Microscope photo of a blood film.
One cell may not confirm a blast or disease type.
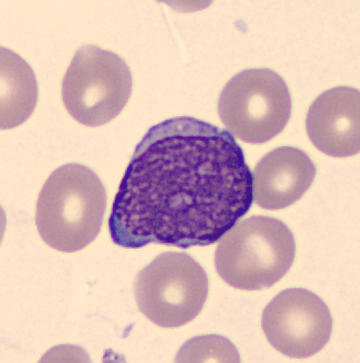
The cell is a lymphoblast.